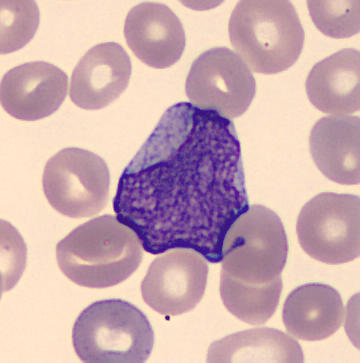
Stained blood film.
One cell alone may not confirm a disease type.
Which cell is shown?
The cell is a myeloblast.